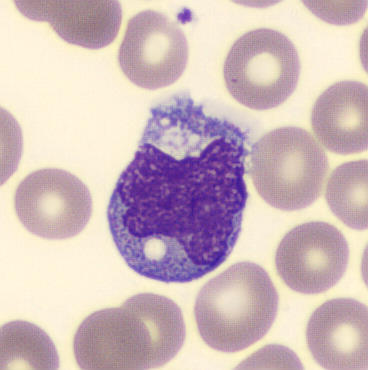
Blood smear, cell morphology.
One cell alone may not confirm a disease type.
Cell type: monocyte.